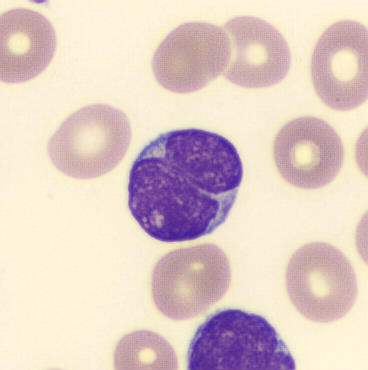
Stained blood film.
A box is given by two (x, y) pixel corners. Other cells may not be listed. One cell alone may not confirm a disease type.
(125, 123)-(246, 244): mantle cell lymphoma cell